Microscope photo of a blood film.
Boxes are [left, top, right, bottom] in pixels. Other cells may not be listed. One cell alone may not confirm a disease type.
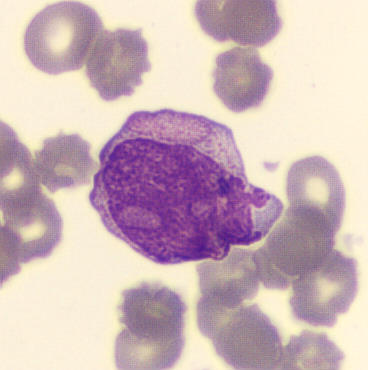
Acute promyelocytic leukemia (AML-M3) cell: [88, 106, 266, 268]